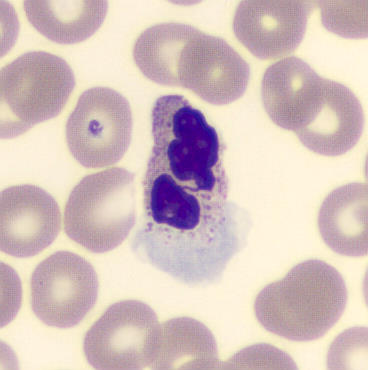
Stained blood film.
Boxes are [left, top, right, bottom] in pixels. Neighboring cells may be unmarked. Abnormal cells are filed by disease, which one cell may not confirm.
Neutrophil: [139, 88, 234, 289]